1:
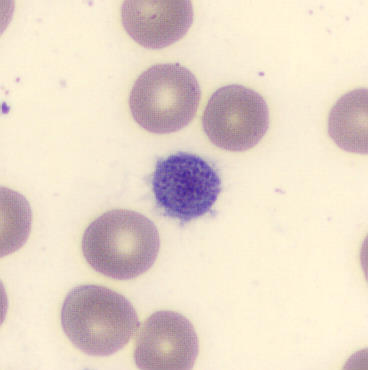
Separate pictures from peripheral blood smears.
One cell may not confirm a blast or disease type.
Giant platelet.
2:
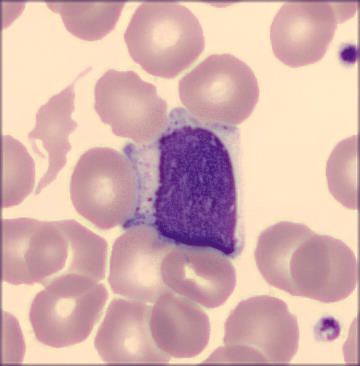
Large granular lymphocyte.
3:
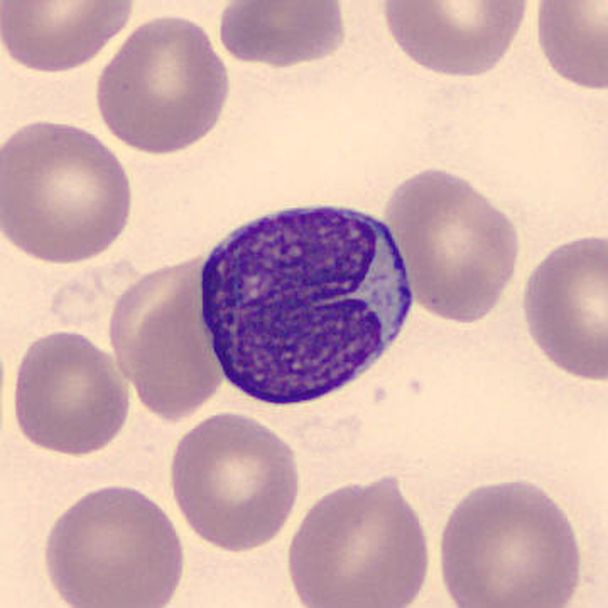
Marginal zone lymphoma cell.